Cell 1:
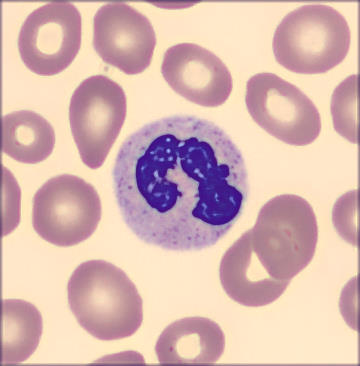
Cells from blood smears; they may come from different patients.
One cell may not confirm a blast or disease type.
Neutrophil.
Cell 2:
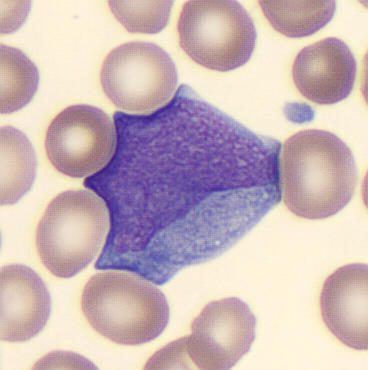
Undifferentiated blast.